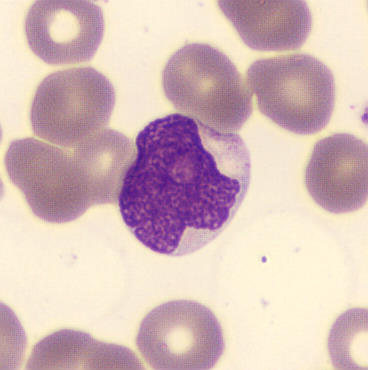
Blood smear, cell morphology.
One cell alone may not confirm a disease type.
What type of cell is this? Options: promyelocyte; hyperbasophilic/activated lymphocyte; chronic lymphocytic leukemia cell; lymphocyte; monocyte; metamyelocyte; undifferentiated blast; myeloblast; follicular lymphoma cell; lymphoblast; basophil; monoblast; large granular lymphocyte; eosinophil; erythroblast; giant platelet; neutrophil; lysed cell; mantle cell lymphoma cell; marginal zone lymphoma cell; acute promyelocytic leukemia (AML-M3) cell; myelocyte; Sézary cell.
Myeloblast or monoblast (labeled differently on repeated readings).